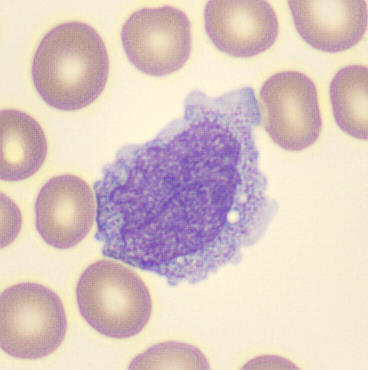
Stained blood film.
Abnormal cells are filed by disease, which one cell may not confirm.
Cell type: monocyte.